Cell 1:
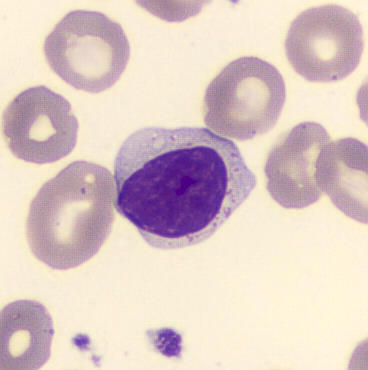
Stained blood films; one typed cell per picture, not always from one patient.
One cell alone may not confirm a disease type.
Large granular lymphocyte.
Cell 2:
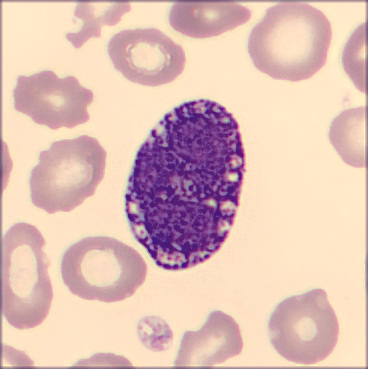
Basophil.